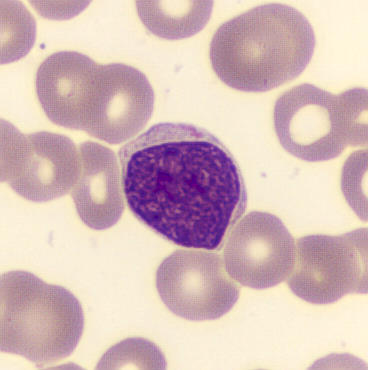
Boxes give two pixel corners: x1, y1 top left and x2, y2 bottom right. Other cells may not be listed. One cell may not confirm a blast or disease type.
Stained blood film.
Myeloblast: x1=121 y1=118 x2=247 y2=251